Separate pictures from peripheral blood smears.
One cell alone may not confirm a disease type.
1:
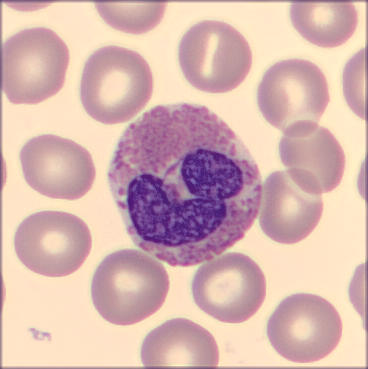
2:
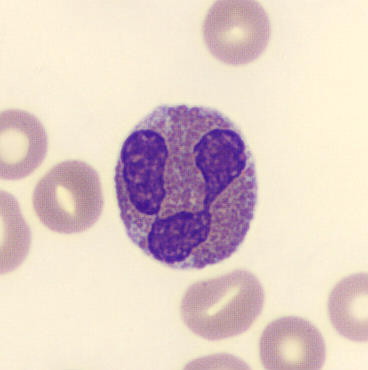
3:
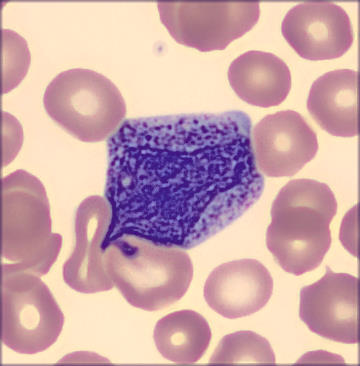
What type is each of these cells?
1: eosinophil
2: eosinophil
3: myelocyte